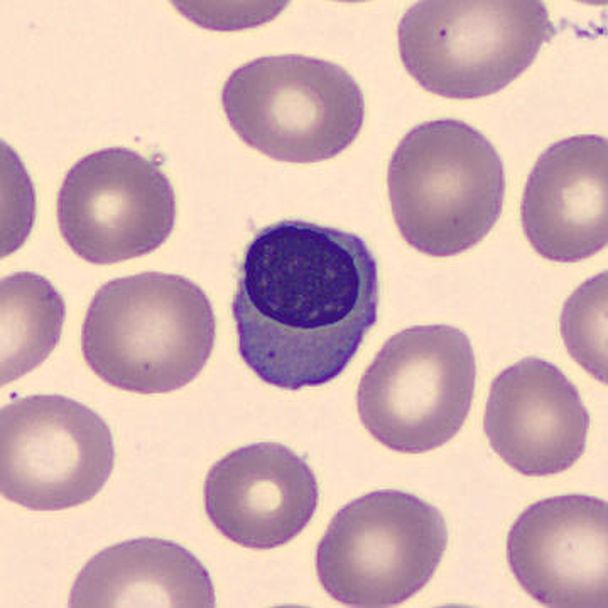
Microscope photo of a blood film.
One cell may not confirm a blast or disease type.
This is an erythroblast.